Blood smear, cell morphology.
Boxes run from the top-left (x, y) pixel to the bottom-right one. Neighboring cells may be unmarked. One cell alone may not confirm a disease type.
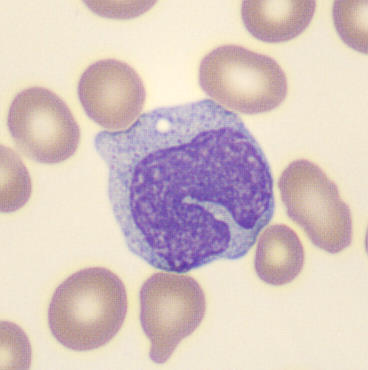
Monocyte: (93, 95) to (282, 278)